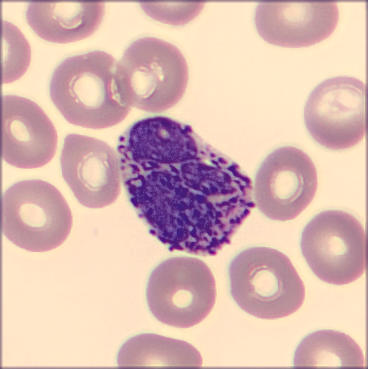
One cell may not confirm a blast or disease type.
Blood smear, cell morphology.
Basophil.